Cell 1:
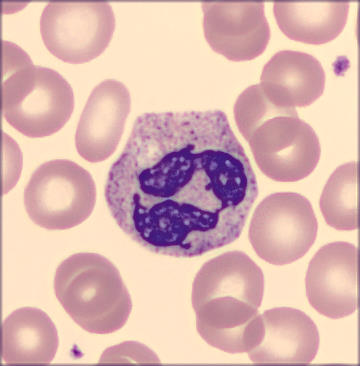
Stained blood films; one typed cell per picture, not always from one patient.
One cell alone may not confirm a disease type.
Neutrophil.
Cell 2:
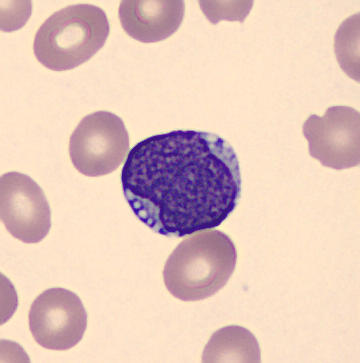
Lymphoblast.
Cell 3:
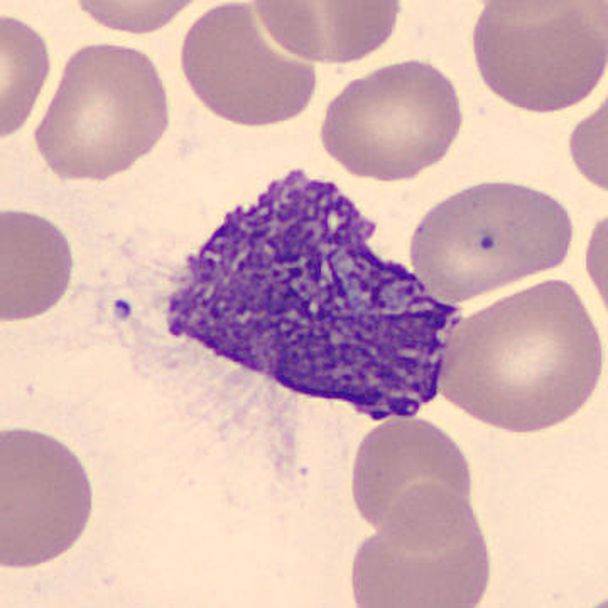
Lysed cell.